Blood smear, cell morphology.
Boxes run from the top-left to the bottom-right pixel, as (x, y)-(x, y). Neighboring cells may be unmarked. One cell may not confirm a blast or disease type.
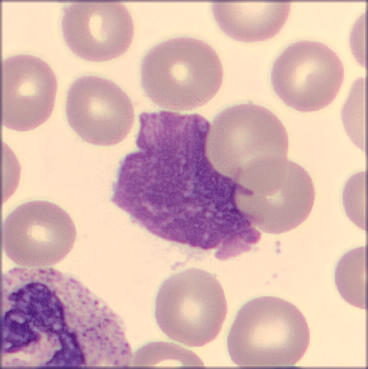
(1, 246)-(110, 369): neutrophil
(109, 110)-(259, 262): lysed cell